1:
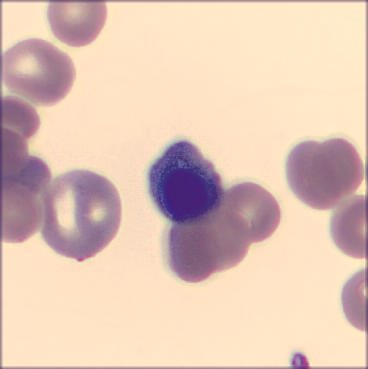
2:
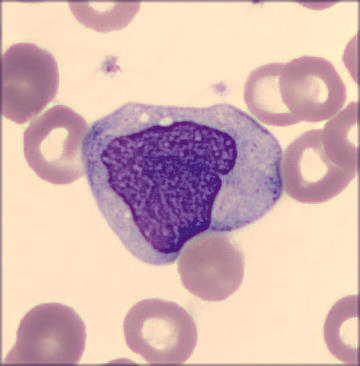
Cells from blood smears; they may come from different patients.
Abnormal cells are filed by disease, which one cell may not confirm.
1: erythroblast
2: monocyte